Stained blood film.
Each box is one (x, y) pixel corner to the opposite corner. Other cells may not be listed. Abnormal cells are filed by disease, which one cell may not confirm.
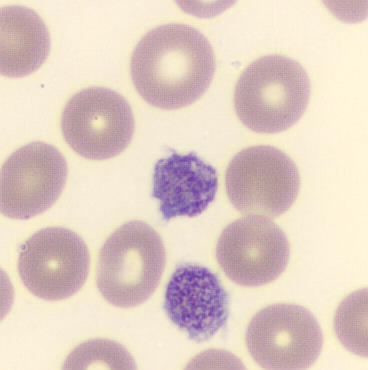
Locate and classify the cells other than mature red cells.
Giant platelet: (150, 152) to (220, 219)